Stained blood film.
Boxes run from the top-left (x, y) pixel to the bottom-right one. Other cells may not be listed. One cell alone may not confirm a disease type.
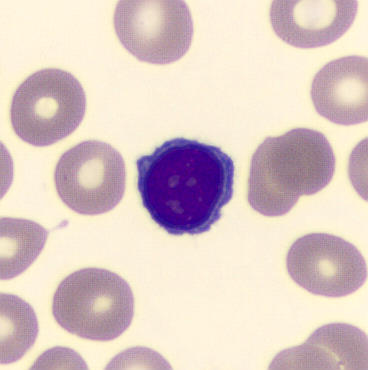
Lymphocyte: (134, 134) to (237, 237)